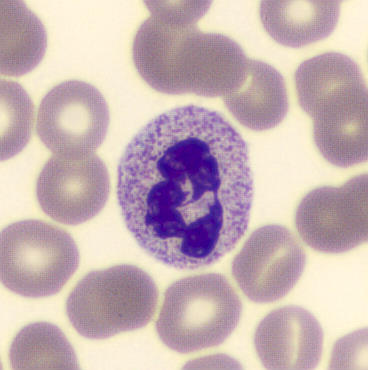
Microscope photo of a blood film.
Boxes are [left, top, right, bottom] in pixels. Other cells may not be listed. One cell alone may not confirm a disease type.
[114, 103, 259, 271]: neutrophil